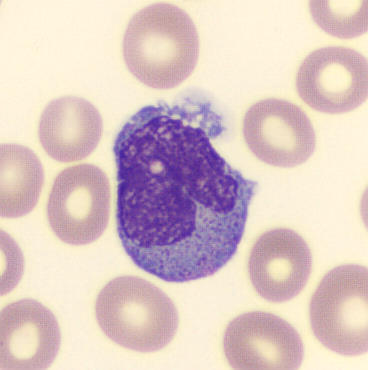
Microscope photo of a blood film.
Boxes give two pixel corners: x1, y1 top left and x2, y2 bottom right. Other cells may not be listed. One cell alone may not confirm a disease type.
x1=110 y1=90 x2=258 y2=288: monocyte